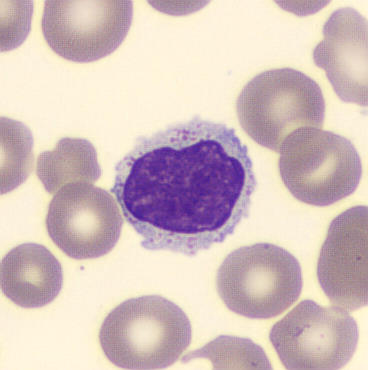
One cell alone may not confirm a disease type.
Stained blood film.
Lymphocyte.